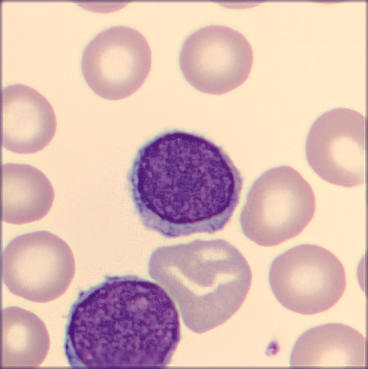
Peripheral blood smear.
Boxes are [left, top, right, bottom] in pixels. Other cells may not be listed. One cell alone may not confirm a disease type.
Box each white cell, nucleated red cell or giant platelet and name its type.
Marginal zone lymphoma cell: [54, 259, 199, 369]
Marginal zone lymphoma cell: [127, 128, 242, 238]